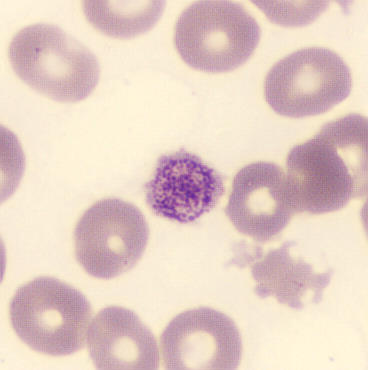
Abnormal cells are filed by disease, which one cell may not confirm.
Microscope photo of a blood film.
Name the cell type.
This is a giant platelet.